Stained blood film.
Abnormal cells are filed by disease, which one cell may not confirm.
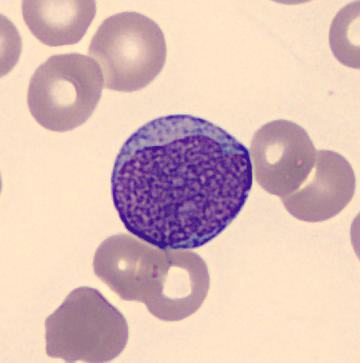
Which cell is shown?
Myeloblast.